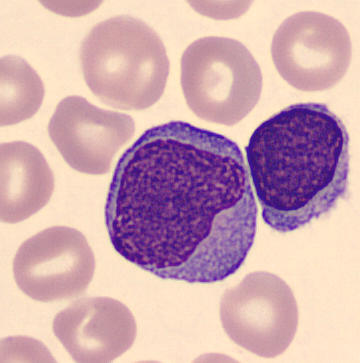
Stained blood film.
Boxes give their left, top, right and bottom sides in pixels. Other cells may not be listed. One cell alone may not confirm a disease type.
Marginal zone lymphoma cell: left=102, top=119, right=259, bottom=285
Marginal zone lymphoma cell: left=245, top=100, right=350, bottom=234